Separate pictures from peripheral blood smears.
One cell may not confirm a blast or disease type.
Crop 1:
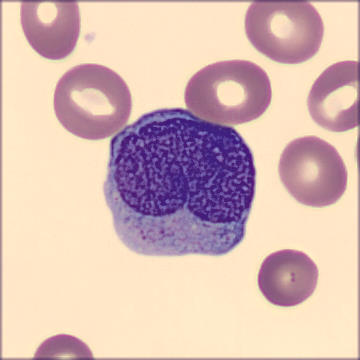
Acute promyelocytic leukemia (AML-M3) cell.
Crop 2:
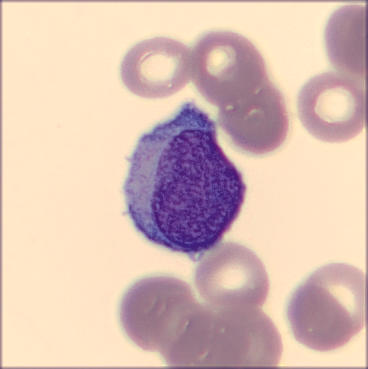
Lymphocyte.
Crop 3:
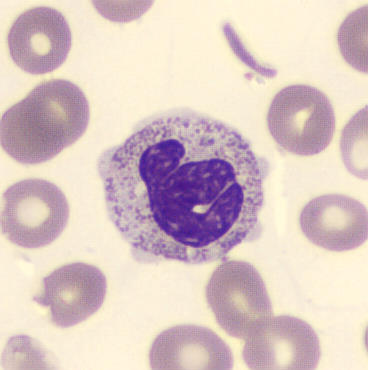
Neutrophil.